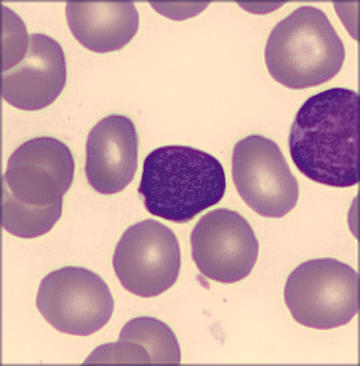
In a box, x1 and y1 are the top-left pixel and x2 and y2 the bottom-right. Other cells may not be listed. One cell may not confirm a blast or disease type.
Peripheral blood smear.
x1=137 y1=143 x2=225 y2=221: follicular lymphoma cell
x1=276 y1=80 x2=360 y2=177: follicular lymphoma cell